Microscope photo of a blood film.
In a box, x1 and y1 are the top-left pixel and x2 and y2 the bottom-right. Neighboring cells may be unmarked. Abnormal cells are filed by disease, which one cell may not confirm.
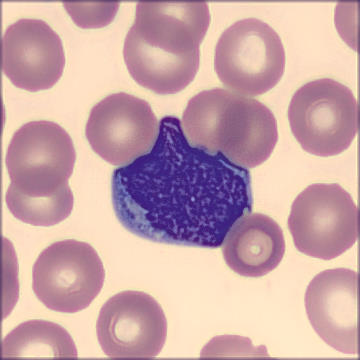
x1=108 y1=118 x2=254 y2=252: lymphoblast